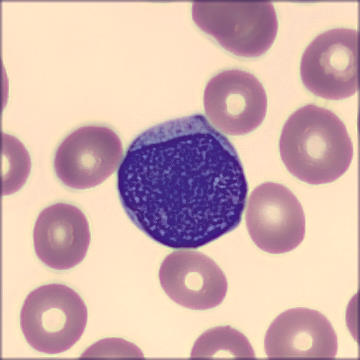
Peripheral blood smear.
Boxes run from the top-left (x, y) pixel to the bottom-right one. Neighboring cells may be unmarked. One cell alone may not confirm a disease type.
Myeloblast: (115, 114) to (250, 252)